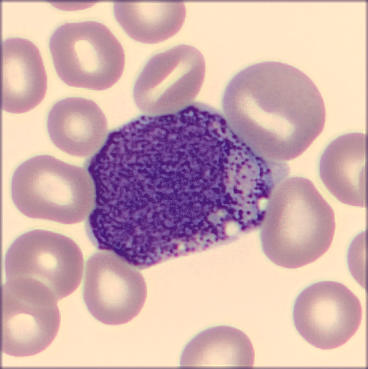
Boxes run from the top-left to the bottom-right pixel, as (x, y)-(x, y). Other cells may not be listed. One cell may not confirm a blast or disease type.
Microscope photo of a blood film.
Promyelocyte: (84, 100)-(274, 267)